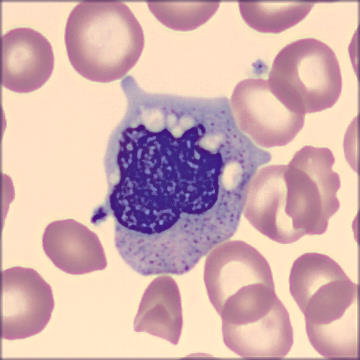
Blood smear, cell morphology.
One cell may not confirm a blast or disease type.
Monocyte.